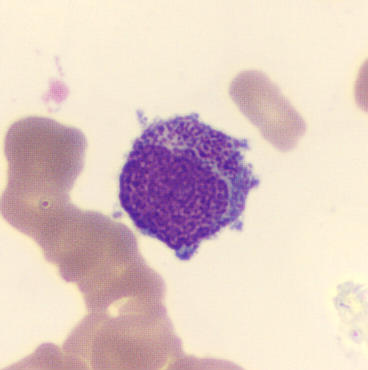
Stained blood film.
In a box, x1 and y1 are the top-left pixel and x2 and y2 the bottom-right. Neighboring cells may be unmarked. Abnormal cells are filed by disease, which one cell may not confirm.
Acute promyelocytic leukemia (AML-M3) cell: x1=115 y1=109 x2=259 y2=261